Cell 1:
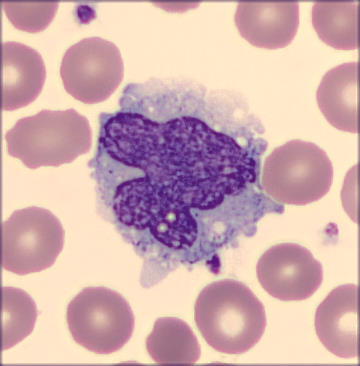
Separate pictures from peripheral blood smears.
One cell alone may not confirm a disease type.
Monocyte.
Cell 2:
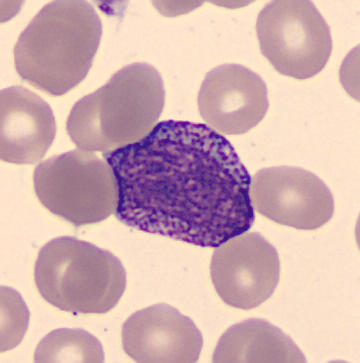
Promyelocyte.
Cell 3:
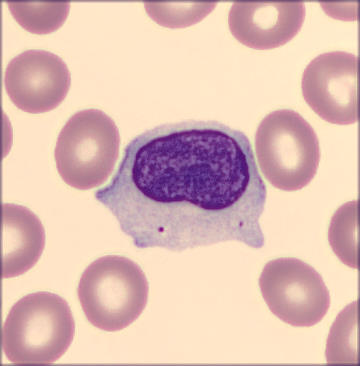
Large granular lymphocyte.